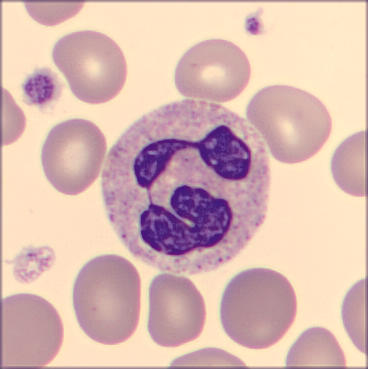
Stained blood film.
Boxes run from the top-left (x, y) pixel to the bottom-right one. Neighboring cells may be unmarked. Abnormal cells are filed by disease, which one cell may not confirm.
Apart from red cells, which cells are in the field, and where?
Neutrophil: (99, 97) to (271, 277)